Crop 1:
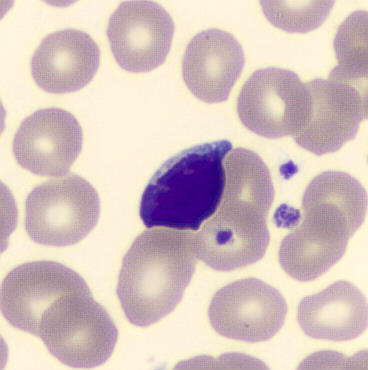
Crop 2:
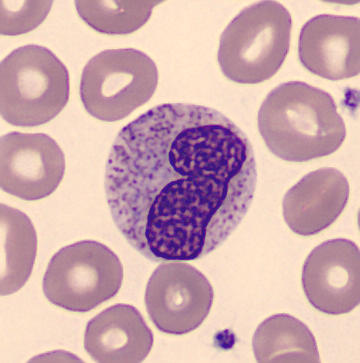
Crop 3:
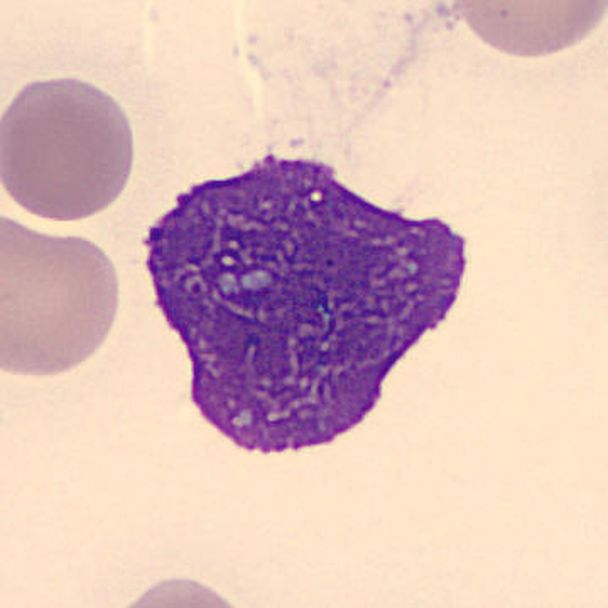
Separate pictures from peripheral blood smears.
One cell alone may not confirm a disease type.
Crop 1: chronic lymphocytic leukemia cell
Crop 2: metamyelocyte
Crop 3: lysed cell